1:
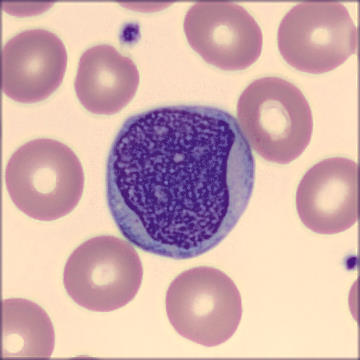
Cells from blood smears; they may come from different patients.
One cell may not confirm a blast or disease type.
Myeloblast.
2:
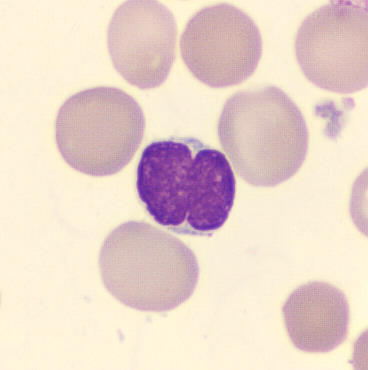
Follicular lymphoma cell.